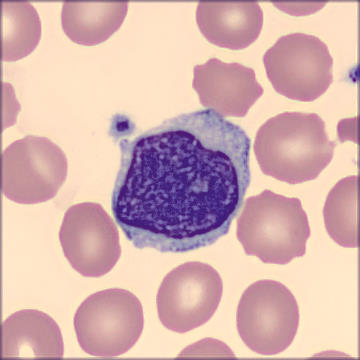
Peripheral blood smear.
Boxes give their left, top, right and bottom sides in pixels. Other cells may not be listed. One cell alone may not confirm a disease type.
Chronic lymphocytic leukemia cell: left=111, top=108, right=252, bottom=255